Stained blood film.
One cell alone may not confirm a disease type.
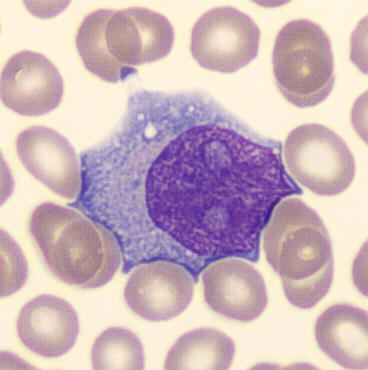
Classified as a monoblast.